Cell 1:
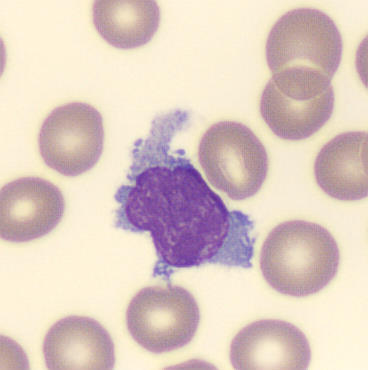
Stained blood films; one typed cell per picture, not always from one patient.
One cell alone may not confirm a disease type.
Large granular lymphocyte.
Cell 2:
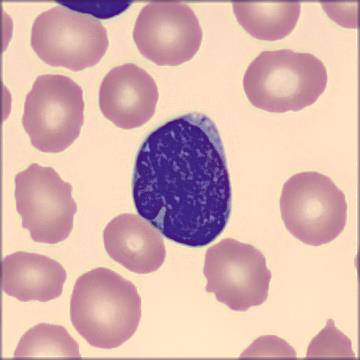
Undifferentiated blast.
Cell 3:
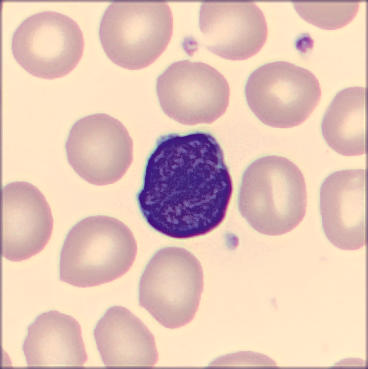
Sézary cell.